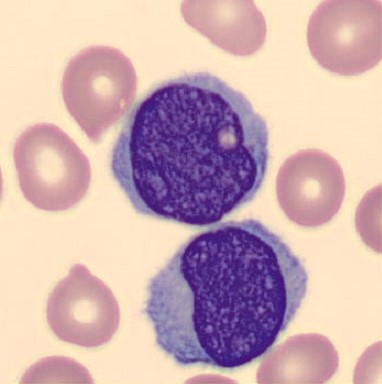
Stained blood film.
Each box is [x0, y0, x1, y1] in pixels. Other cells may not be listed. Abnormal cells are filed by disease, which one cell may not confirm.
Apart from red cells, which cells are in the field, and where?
Mantle cell lymphoma cell: [110, 68, 271, 230]
Mantle cell lymphoma cell: [141, 219, 309, 370]